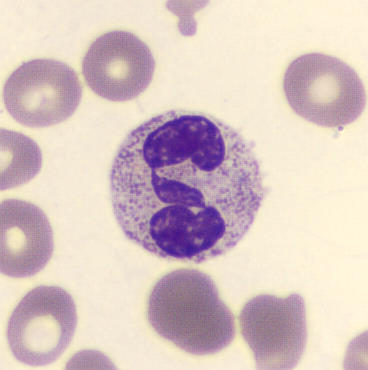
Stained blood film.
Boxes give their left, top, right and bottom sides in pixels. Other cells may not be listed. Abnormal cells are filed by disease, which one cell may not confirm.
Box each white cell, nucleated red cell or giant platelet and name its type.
Neutrophil: left=106, top=108, right=267, bottom=264